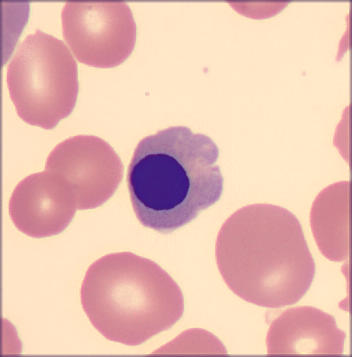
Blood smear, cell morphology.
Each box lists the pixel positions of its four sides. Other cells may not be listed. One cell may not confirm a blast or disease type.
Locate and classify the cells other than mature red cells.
Erythroblast: left=126, top=125, right=223, bottom=232